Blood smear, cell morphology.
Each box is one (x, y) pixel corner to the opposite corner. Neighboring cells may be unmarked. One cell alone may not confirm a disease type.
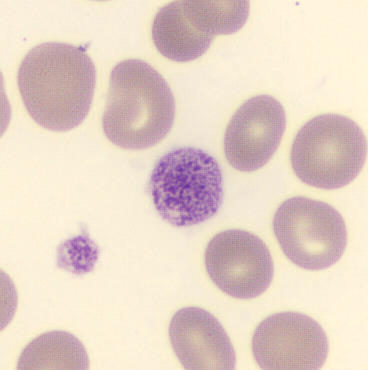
Giant platelet: (146, 146) to (226, 228)